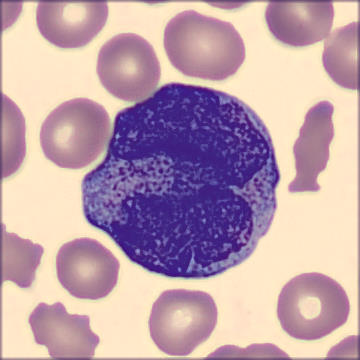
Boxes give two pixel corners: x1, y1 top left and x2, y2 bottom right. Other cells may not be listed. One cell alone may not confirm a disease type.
Peripheral blood smear.
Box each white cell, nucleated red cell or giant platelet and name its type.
Acute promyelocytic leukemia (AML-M3) cell: x1=82 y1=82 x2=279 y2=282